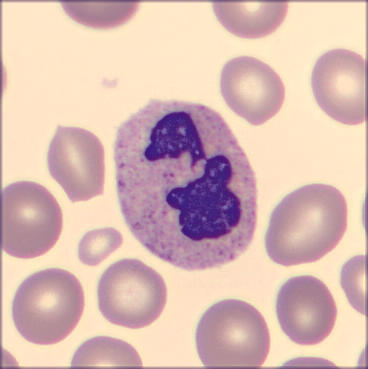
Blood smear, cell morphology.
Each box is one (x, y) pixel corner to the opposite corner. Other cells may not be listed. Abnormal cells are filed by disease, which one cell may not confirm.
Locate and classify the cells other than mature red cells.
Neutrophil: (112, 99) to (258, 272)